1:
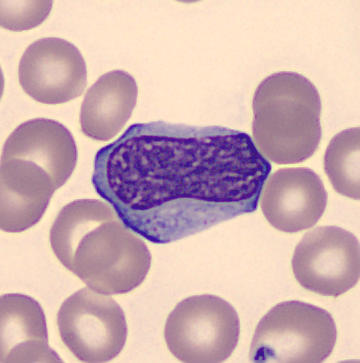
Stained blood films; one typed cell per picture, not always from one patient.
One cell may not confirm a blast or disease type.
Hyperbasophilic/activated lymphocyte.
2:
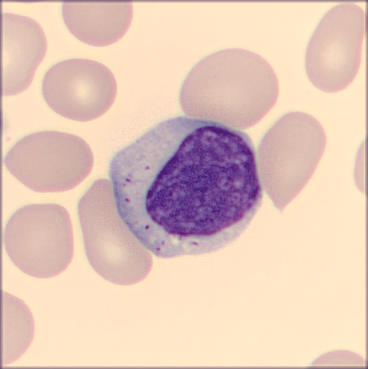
Large granular lymphocyte.
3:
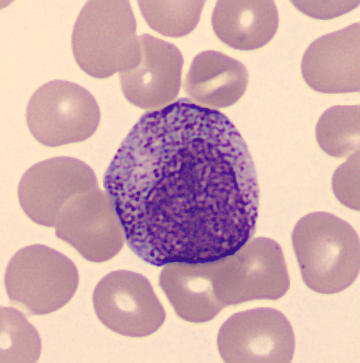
Promyelocyte.
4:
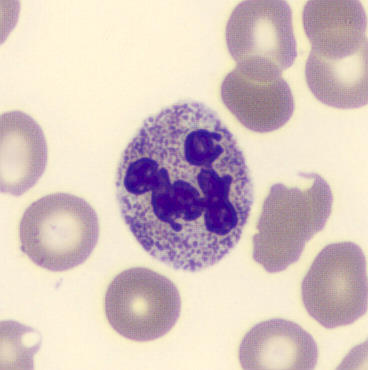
Neutrophil.